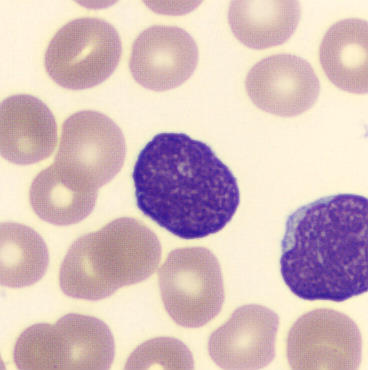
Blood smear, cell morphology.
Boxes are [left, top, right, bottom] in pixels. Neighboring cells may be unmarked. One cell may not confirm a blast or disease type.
[130, 127, 242, 240]: mantle cell lymphoma cell